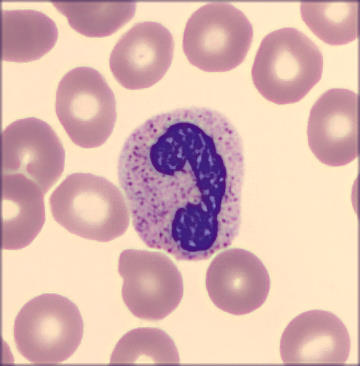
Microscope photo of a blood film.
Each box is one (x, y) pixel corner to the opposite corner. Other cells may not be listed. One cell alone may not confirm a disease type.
Neutrophil: (117, 106) to (247, 262)